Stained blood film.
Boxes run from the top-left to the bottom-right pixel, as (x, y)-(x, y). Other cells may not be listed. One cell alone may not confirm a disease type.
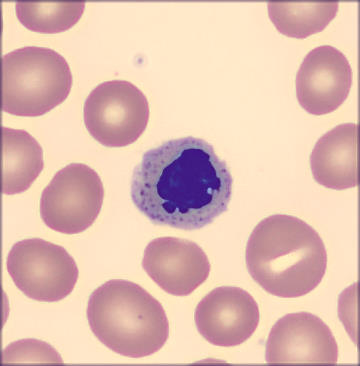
(129, 133)-(233, 230): erythroblast